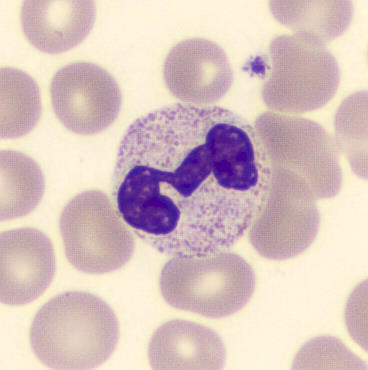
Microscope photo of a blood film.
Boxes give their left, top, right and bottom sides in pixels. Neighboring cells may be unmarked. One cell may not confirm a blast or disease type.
Neutrophil: left=111, top=100, right=264, bottom=260